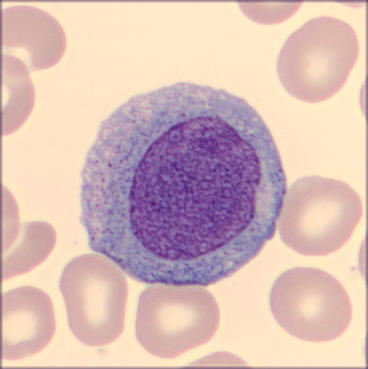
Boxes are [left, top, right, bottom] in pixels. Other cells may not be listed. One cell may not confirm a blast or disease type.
Blood smear, cell morphology.
Monoblast: [79, 79, 286, 289]